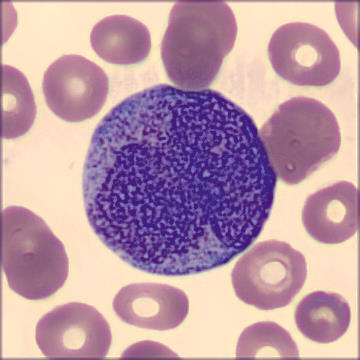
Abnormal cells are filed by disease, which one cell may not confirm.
Peripheral blood smear.
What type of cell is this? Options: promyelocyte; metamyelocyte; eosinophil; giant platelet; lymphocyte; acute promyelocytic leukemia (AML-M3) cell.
Acute promyelocytic leukemia (AML-M3) cell.